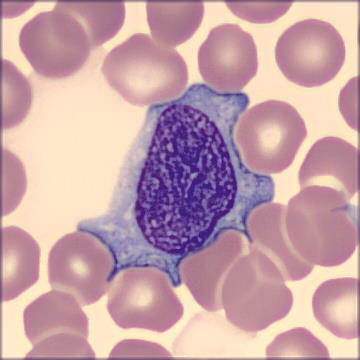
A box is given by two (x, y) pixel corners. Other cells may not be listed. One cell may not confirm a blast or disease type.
Peripheral blood smear.
(108, 83)-(265, 256): hyperbasophilic/activated lymphocyte